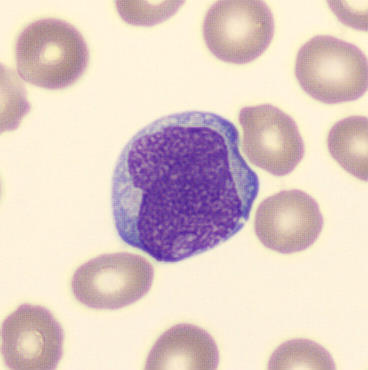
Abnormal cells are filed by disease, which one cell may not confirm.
Blood smear, cell morphology.
Myeloblast.